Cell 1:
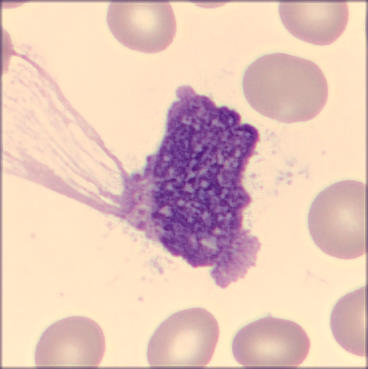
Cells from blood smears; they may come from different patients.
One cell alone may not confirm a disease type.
Lysed cell.
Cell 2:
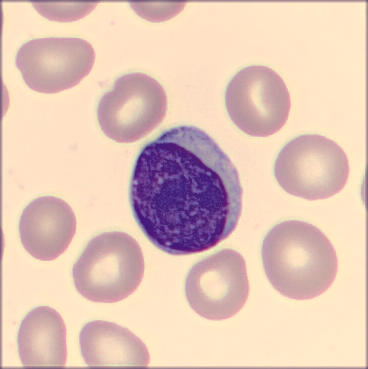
Chronic lymphocytic leukemia cell.
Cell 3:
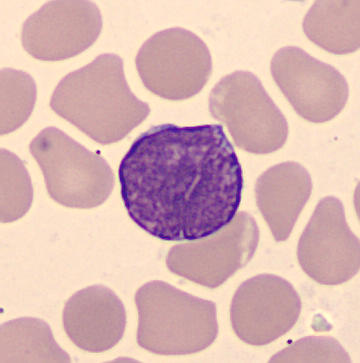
Mantle cell lymphoma cell.
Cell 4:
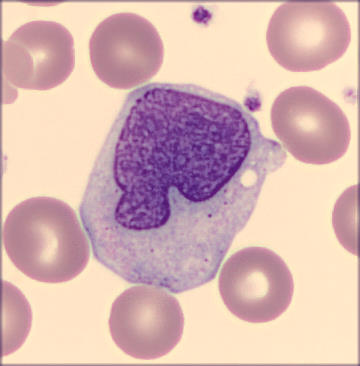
Monocyte.
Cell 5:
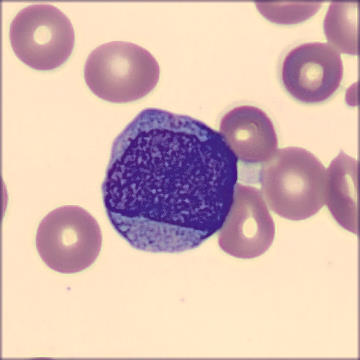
Acute promyelocytic leukemia (AML-M3) cell.
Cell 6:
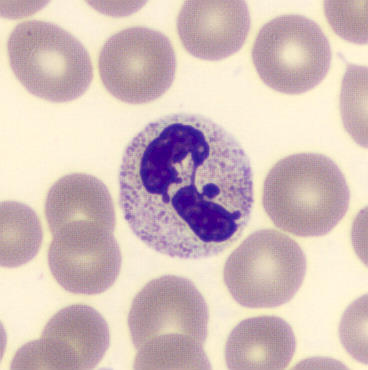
Neutrophil.